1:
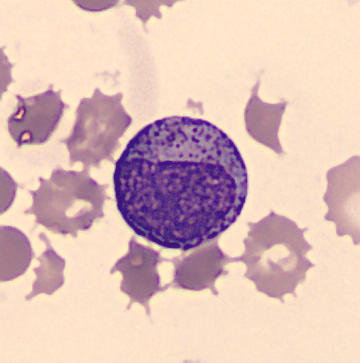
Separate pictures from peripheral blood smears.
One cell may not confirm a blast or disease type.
Myelocyte.
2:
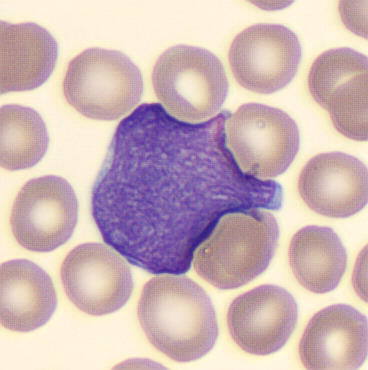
Mantle cell lymphoma cell.